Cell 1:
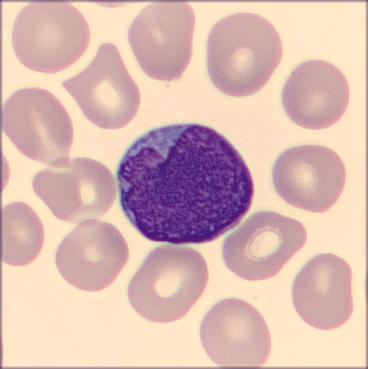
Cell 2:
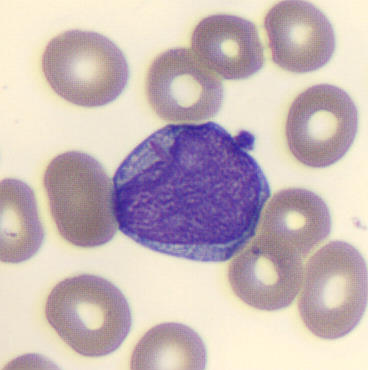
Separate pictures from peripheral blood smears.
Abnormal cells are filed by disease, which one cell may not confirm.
Cell 1: lymphoblast
Cell 2: myeloblast